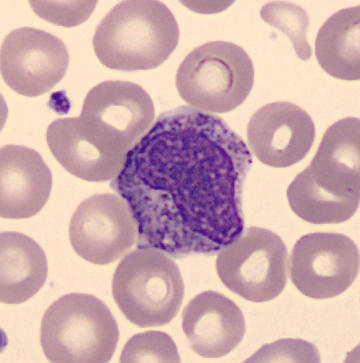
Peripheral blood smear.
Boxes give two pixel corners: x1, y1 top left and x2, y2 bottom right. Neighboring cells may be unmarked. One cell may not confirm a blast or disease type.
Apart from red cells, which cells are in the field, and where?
Metamyelocyte: x1=114 y1=105 x2=253 y2=258